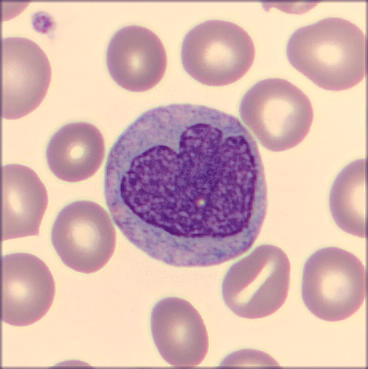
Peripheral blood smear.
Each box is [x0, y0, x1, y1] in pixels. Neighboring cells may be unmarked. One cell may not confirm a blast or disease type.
[102, 102, 270, 269]: monocyte